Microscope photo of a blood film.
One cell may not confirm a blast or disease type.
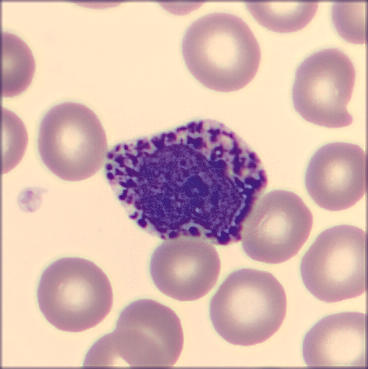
This is a basophil.